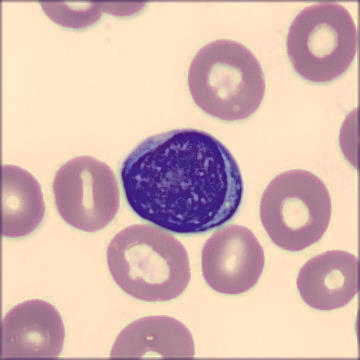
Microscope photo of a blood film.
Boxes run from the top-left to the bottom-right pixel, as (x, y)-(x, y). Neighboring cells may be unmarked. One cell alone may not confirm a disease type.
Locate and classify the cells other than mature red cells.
Lymphocyte: (120, 126)-(244, 236)